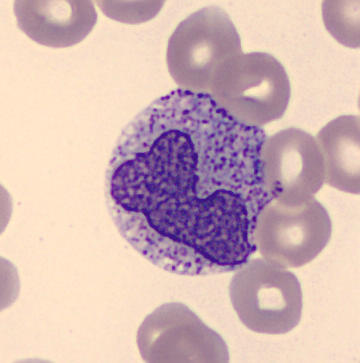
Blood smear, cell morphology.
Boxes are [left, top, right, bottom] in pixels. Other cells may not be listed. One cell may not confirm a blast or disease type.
Metamyelocyte: [102, 86, 273, 278]